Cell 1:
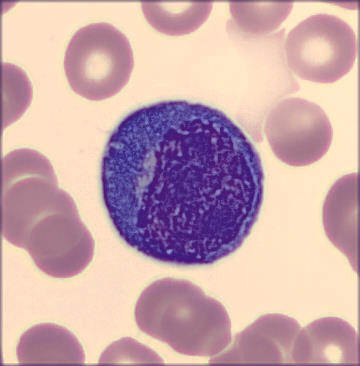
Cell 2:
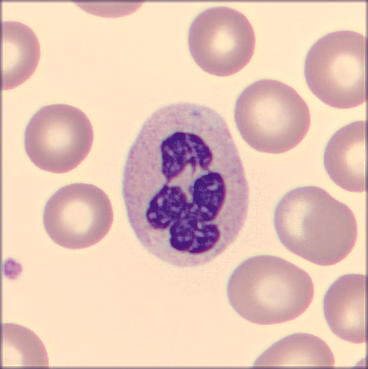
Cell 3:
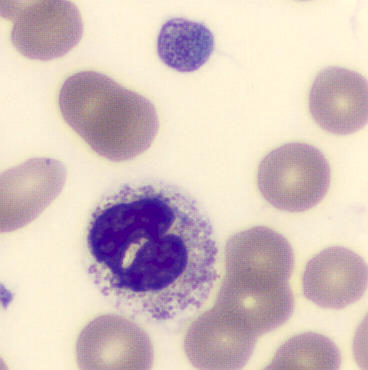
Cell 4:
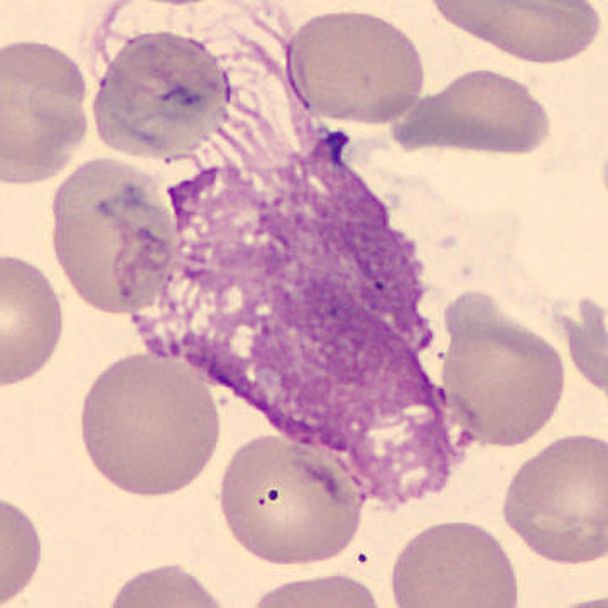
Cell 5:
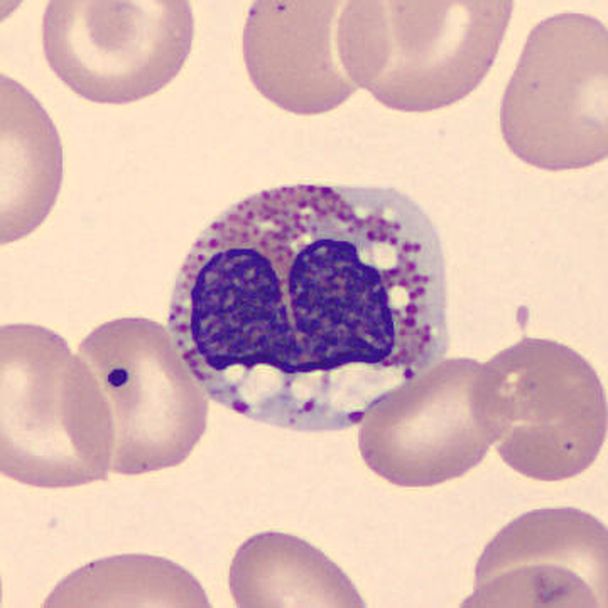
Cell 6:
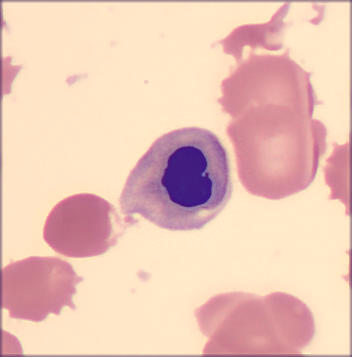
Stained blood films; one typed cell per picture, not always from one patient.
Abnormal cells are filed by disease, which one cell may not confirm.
Cell 1: hyperbasophilic/activated lymphocyte
Cell 2: neutrophil
Cell 3: neutrophil
Cell 4: lysed cell
Cell 5: eosinophil
Cell 6: erythroblast